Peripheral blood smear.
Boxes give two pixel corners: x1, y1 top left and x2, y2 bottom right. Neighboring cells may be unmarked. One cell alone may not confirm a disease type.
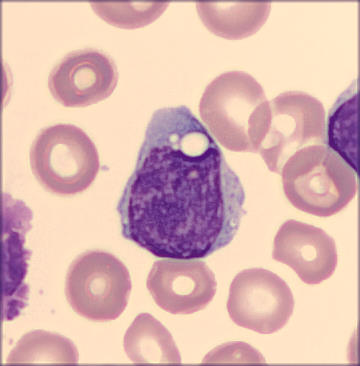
x1=115 y1=102 x2=246 y2=261: chronic lymphocytic leukemia cell